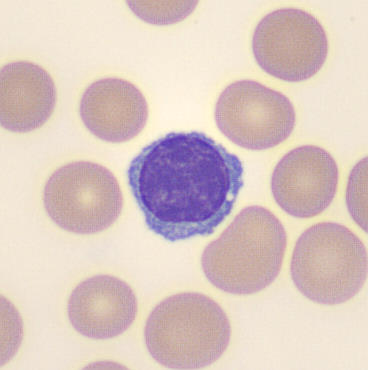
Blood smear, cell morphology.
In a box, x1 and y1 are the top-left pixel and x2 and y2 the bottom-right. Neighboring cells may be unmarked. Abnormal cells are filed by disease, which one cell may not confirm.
Chronic lymphocytic leukemia cell: x1=126 y1=127 x2=245 y2=242